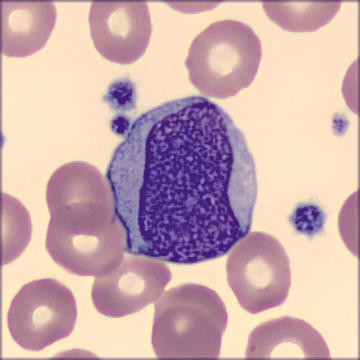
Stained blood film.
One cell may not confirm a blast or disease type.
The cell is a myeloblast.